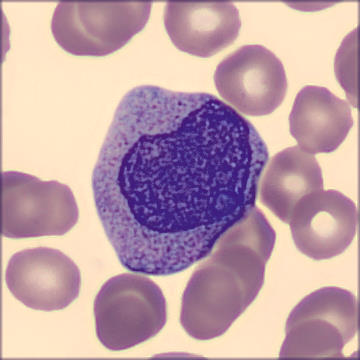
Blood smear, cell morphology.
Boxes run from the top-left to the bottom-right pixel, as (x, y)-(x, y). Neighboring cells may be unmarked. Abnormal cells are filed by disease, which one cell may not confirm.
Acute promyelocytic leukemia (AML-M3) cell: (90, 83)-(264, 279)